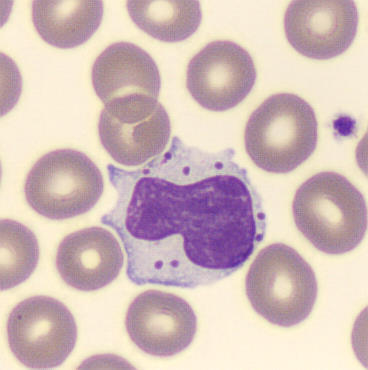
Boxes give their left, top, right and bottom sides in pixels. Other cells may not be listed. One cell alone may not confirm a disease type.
Microscope photo of a blood film.
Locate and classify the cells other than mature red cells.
Large granular lymphocyte: left=101, top=139, right=263, bottom=290